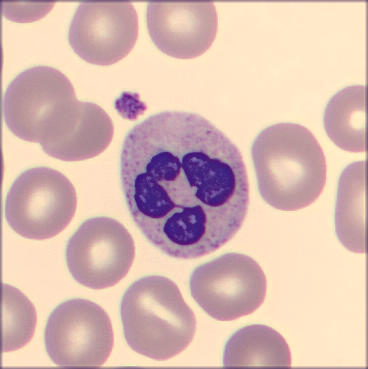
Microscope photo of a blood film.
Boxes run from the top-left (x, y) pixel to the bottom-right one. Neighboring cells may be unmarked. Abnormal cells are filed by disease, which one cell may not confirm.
Neutrophil: (119, 109) to (250, 262)